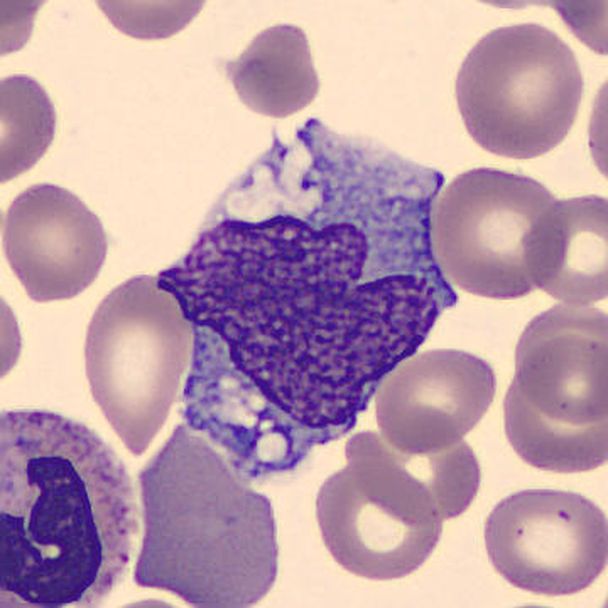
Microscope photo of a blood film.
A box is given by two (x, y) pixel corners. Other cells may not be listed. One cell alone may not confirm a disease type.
Monocyte: (157, 109)-(458, 481)